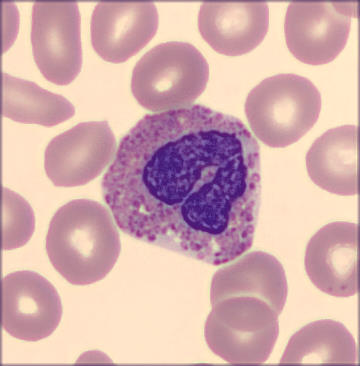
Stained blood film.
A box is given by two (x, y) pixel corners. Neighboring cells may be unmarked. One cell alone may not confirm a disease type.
Eosinophil: (100, 103)-(263, 267)